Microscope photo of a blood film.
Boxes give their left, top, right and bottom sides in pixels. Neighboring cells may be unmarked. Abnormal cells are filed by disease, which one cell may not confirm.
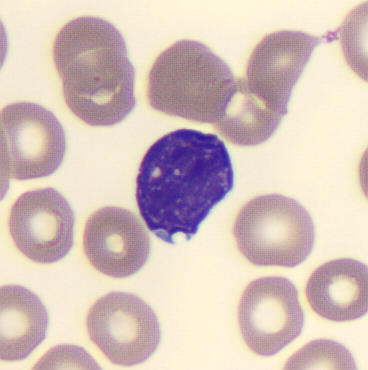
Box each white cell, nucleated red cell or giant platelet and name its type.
Lymphoblast: left=133, top=125, right=237, bottom=246